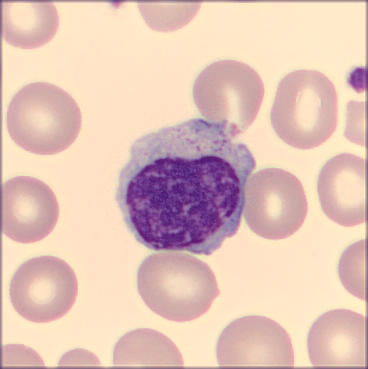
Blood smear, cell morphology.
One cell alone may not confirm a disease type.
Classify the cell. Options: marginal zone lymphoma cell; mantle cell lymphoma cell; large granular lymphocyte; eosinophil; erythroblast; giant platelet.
Large granular lymphocyte.